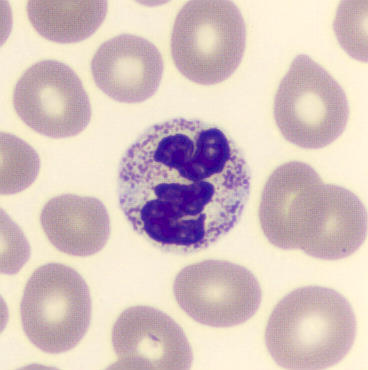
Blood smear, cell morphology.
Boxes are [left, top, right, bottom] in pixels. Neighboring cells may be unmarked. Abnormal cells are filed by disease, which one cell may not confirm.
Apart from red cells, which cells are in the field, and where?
Neutrophil: [113, 115, 252, 258]